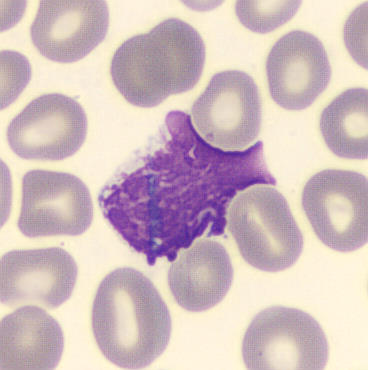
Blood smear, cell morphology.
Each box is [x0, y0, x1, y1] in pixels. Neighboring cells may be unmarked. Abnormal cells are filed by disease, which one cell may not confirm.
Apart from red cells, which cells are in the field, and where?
Lysed cell: [95, 112, 269, 267]